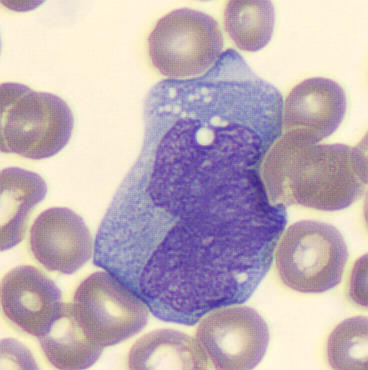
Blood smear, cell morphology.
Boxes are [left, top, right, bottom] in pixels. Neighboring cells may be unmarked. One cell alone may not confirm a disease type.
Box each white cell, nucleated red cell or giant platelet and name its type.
Monoblast: [90, 47, 291, 329]